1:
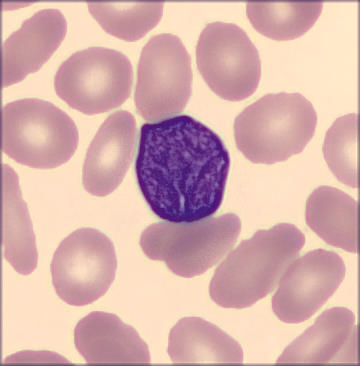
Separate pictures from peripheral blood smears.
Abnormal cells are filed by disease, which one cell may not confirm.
Lymphoblast.
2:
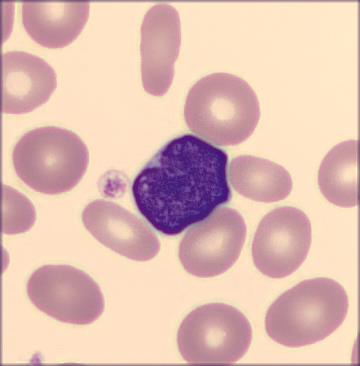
Lymphoblast.
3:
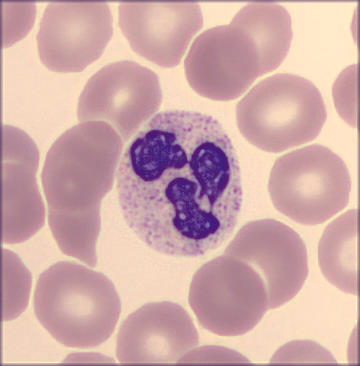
Neutrophil.
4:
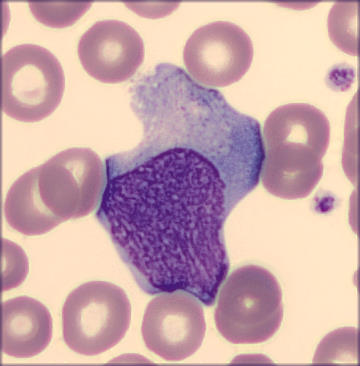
Hyperbasophilic/activated lymphocyte.